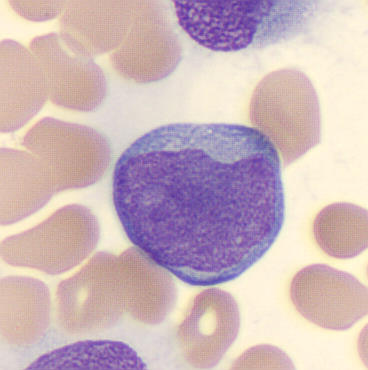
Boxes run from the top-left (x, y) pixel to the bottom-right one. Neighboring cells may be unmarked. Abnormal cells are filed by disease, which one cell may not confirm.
Blood smear, cell morphology.
Myeloblast: (110, 116) to (288, 288)